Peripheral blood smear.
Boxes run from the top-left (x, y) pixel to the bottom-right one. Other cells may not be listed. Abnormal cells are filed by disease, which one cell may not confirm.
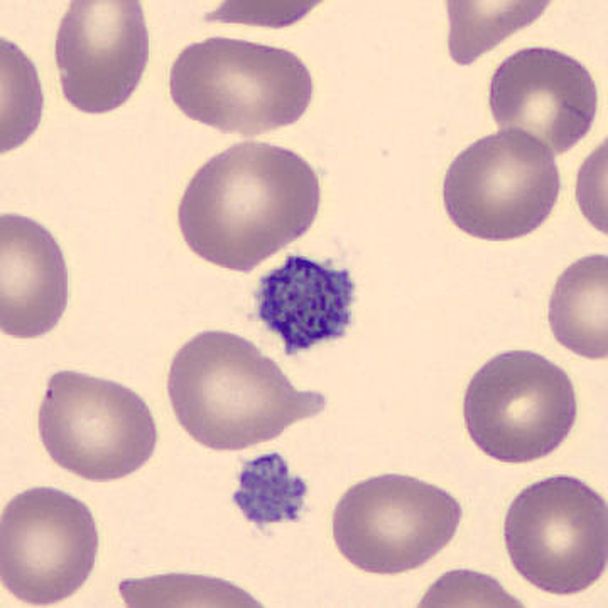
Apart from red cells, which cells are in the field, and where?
Giant platelet: (267, 225) to (363, 373)